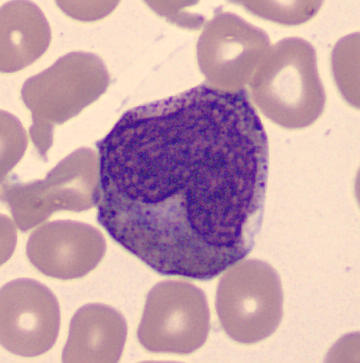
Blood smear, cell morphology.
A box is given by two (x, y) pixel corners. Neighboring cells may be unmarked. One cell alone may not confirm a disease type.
Promyelocyte: (92, 78)-(271, 283)